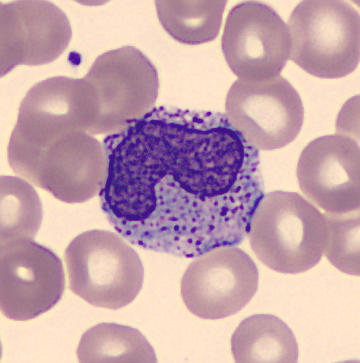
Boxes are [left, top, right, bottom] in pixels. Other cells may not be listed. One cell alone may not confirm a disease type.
Stained blood film.
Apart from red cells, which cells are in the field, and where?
Metamyelocyte: [97, 101, 266, 259]